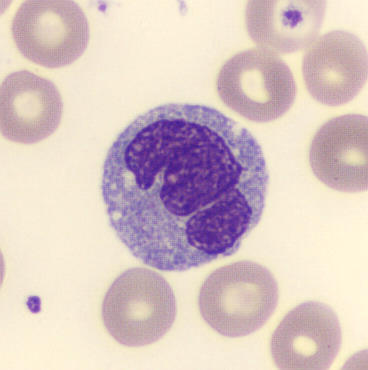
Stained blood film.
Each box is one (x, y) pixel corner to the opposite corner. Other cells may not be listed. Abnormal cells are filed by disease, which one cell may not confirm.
Monocyte: (97, 99) to (271, 274)